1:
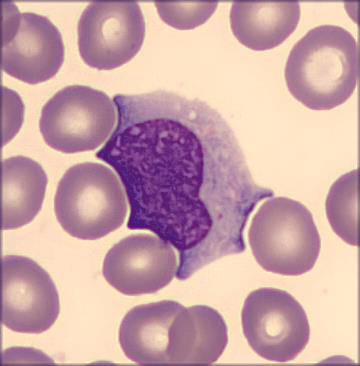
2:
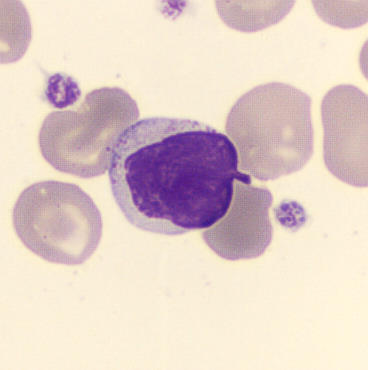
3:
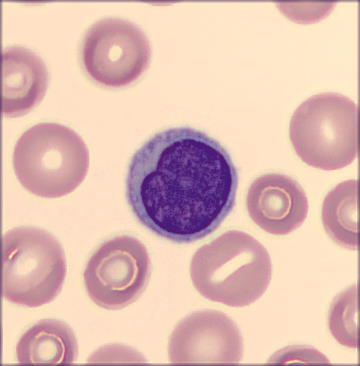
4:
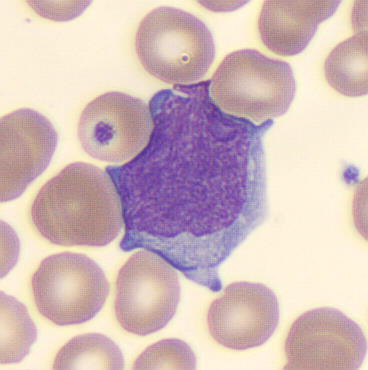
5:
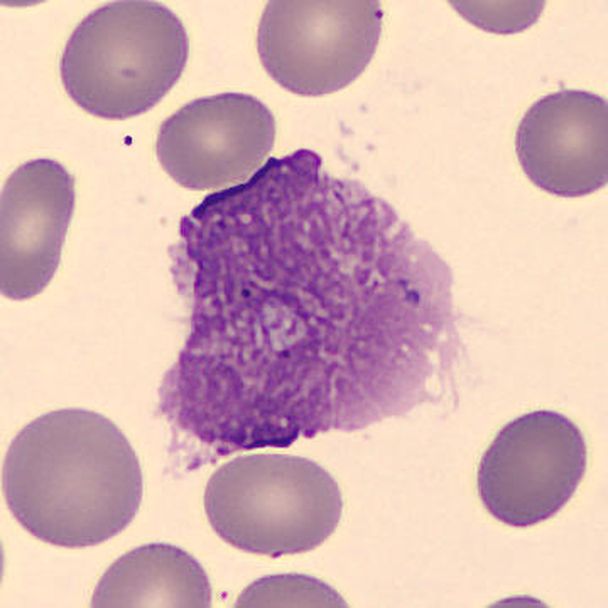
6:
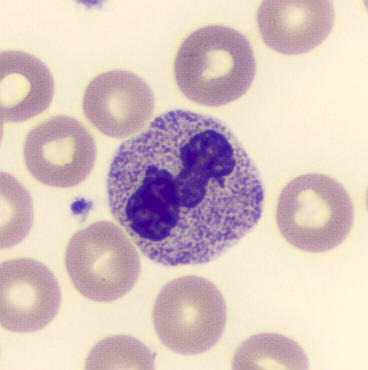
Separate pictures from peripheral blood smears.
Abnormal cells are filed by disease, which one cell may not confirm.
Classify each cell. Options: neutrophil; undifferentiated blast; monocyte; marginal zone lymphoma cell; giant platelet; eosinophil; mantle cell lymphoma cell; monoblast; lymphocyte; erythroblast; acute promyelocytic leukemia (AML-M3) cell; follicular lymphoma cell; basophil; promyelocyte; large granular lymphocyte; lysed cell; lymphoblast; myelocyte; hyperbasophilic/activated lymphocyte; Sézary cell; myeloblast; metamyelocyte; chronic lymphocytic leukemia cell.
1: hyperbasophilic/activated lymphocyte
2: lymphocyte
3: lymphocyte
4: mantle cell lymphoma cell
5: lysed cell
6: neutrophil